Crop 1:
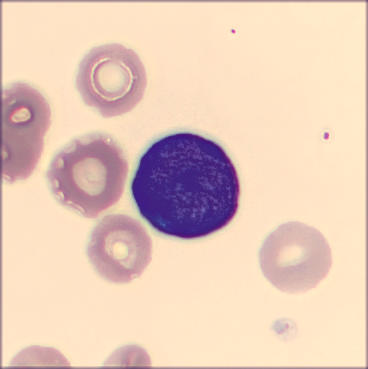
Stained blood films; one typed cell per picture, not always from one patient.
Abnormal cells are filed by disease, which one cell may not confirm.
Lymphoblast.
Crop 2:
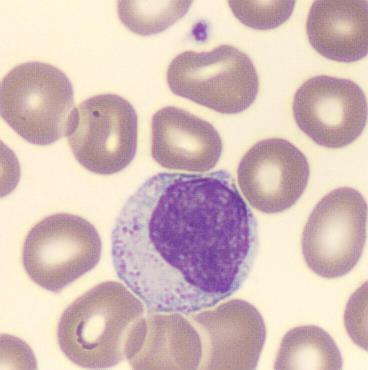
Large granular lymphocyte.